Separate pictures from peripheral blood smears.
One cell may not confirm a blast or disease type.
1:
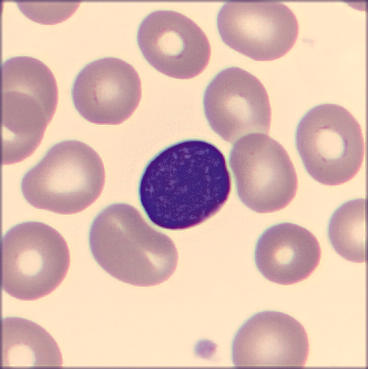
Follicular lymphoma cell.
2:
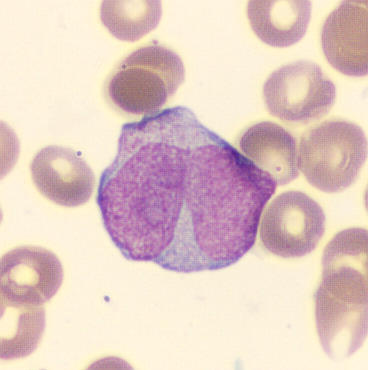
Acute promyelocytic leukemia (AML-M3) cell.
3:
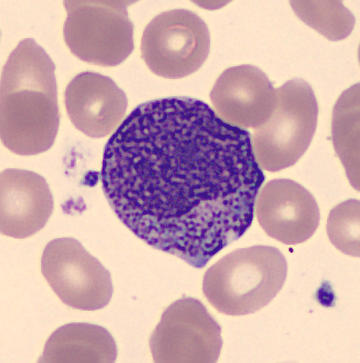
Promyelocyte.
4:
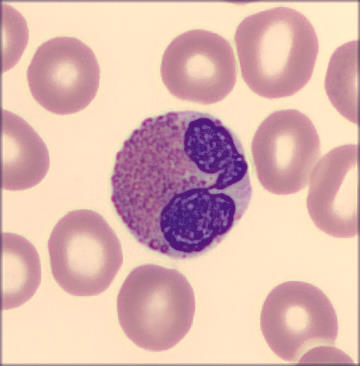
Eosinophil.
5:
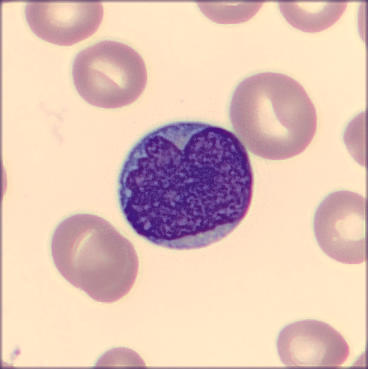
Lymphoblast.
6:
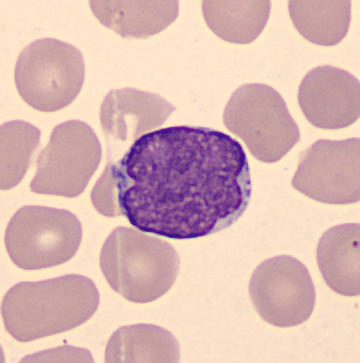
Mantle cell lymphoma cell.